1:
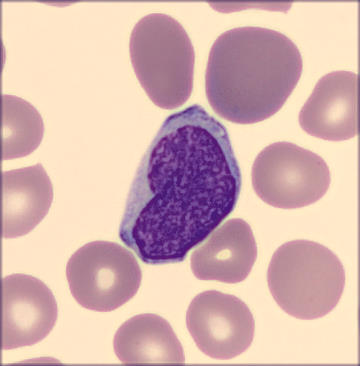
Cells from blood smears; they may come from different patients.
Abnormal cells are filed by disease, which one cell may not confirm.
Follicular lymphoma cell.
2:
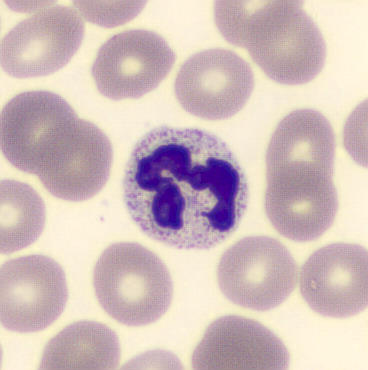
Neutrophil.
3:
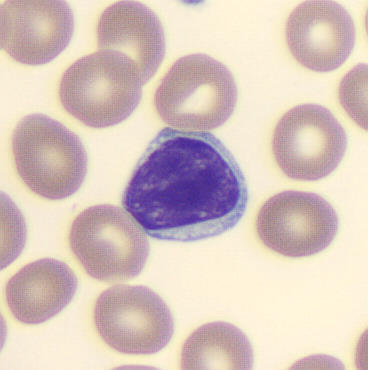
Chronic lymphocytic leukemia cell.
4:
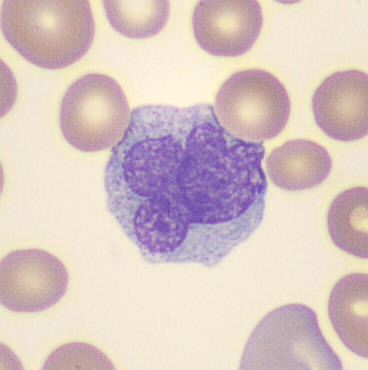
Monocyte.
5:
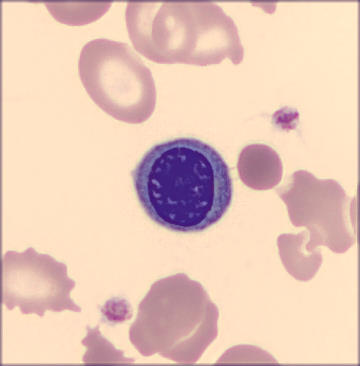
Erythroblast.
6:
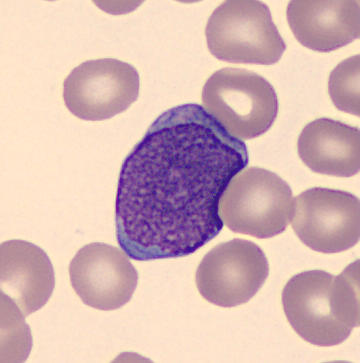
Myeloblast.